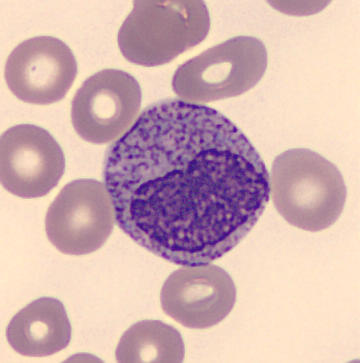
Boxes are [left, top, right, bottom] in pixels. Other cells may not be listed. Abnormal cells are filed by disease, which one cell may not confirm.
Stained blood film.
[99, 97, 271, 268]: myelocyte